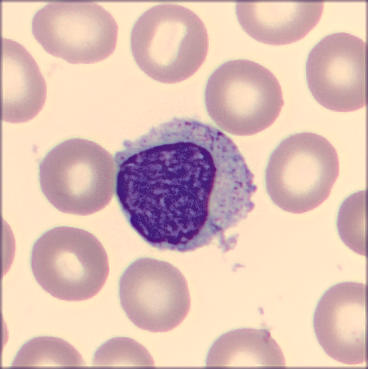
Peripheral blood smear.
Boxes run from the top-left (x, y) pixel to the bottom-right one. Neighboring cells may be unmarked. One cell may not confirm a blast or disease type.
Large granular lymphocyte: (111, 117) to (254, 255)